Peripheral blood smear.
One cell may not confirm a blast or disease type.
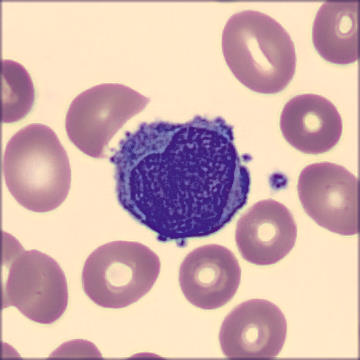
Acute promyelocytic leukemia (AML-M3) cell.